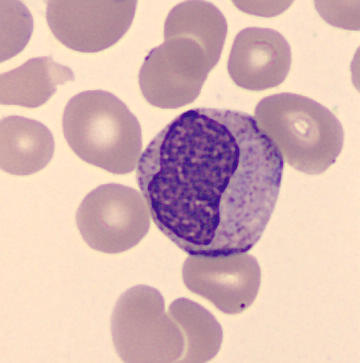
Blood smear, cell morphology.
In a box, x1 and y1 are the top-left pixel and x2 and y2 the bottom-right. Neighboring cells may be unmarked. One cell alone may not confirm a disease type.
x1=134 y1=105 x2=285 y2=259: metamyelocyte